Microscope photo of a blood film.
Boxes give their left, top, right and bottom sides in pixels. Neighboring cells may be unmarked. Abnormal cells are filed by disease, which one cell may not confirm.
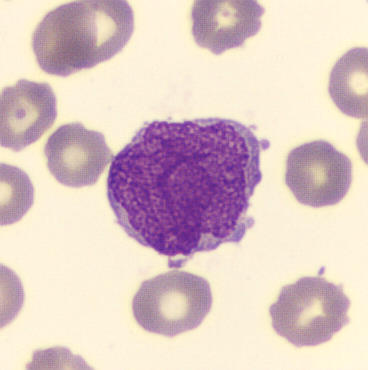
Acute promyelocytic leukemia (AML-M3) cell: left=103, top=115, right=262, bottom=264